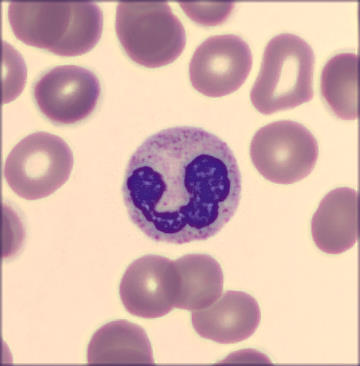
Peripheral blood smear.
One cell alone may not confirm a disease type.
Cell type: neutrophil.